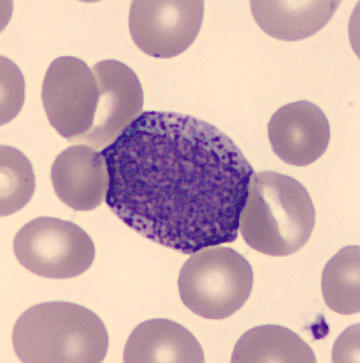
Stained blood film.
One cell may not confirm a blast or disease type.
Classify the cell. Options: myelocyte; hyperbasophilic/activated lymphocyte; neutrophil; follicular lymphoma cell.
Myelocyte.